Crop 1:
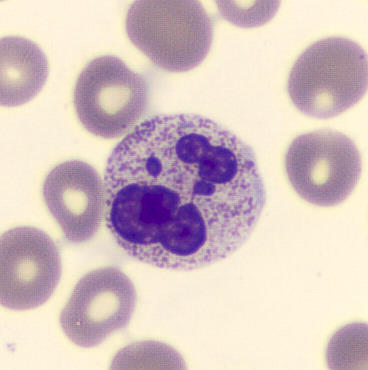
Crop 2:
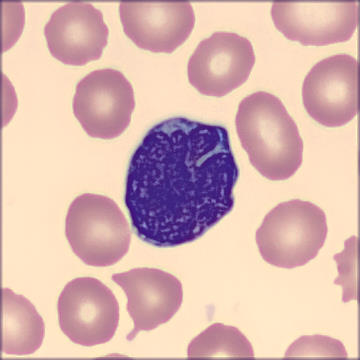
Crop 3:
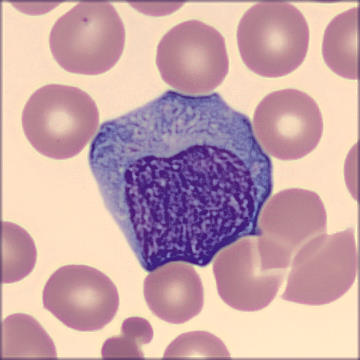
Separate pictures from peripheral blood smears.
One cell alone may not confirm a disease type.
Crop 1: neutrophil
Crop 2: undifferentiated blast
Crop 3: hyperbasophilic/activated lymphocyte